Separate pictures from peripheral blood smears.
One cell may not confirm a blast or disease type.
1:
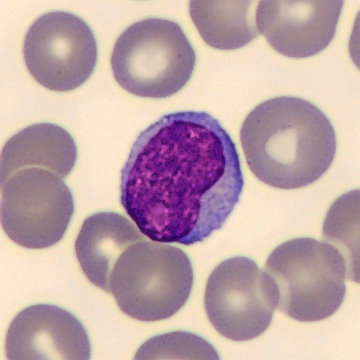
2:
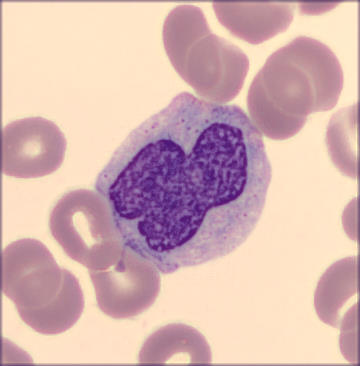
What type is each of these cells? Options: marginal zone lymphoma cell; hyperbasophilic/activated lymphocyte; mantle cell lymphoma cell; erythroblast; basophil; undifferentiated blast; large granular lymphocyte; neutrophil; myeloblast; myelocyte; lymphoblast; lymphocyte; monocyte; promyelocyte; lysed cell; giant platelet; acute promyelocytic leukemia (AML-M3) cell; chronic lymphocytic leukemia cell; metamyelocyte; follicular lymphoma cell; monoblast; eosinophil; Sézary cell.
1: hyperbasophilic/activated lymphocyte
2: monocyte